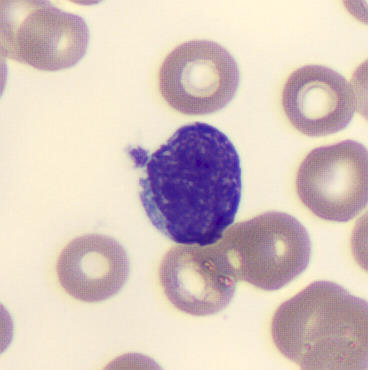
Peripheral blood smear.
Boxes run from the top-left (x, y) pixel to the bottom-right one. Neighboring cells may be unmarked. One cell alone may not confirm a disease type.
Lymphoblast: (136, 118) to (247, 246)